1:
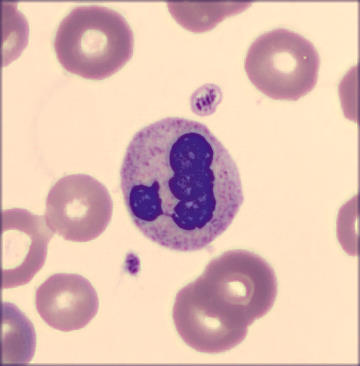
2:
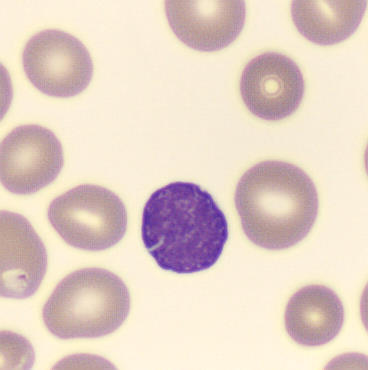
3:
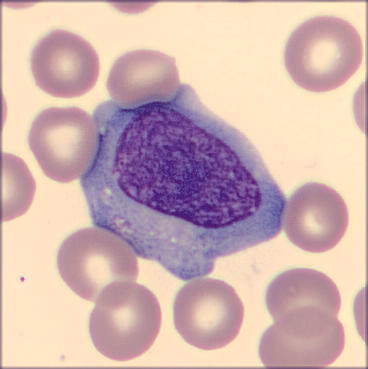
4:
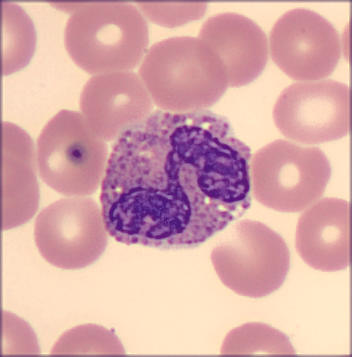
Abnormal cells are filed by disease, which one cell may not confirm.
Stained blood films; one typed cell per picture, not always from one patient.
1: neutrophil
2: follicular lymphoma cell
3: hyperbasophilic/activated lymphocyte
4: eosinophil